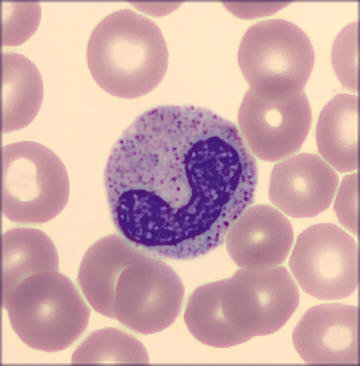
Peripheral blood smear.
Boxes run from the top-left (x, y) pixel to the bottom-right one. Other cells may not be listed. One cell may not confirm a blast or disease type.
(102, 102) to (256, 260): neutrophil